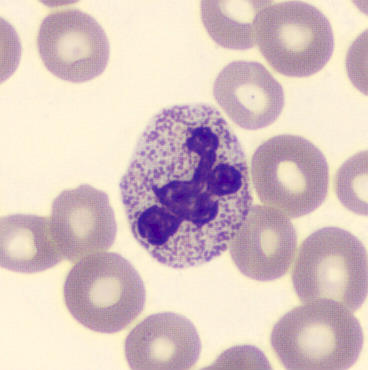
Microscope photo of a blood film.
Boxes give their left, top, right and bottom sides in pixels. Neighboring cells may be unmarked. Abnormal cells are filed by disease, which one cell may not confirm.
Neutrophil: left=117, top=102, right=256, bottom=270